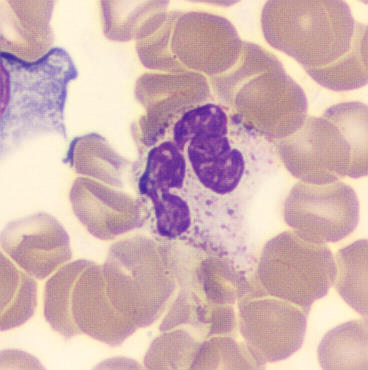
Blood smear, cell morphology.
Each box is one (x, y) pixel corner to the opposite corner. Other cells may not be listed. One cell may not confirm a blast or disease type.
Neutrophil: (131, 99) to (272, 256)